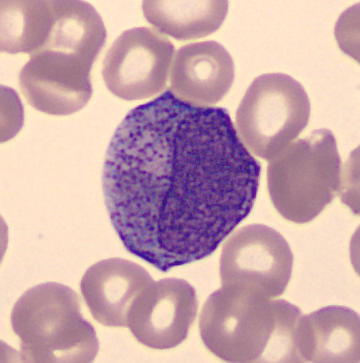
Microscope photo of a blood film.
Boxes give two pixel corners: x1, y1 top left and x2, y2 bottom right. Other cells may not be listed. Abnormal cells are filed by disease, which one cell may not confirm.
Promyelocyte: x1=98 y1=88 x2=260 y2=271